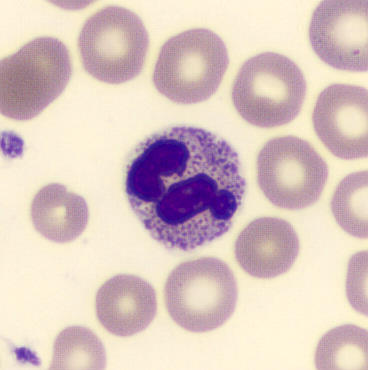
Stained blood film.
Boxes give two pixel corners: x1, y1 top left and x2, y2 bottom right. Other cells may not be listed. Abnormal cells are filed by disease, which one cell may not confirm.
Neutrophil: x1=122 y1=122 x2=248 y2=254